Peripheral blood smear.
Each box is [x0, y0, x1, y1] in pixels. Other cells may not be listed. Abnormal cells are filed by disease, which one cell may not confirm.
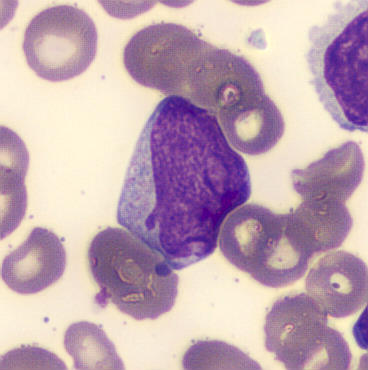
Monoblast: [101, 88, 239, 261]